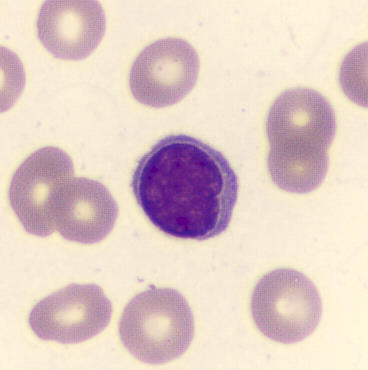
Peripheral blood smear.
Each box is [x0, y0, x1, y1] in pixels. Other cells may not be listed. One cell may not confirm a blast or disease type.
[130, 132, 241, 241]: lymphocyte